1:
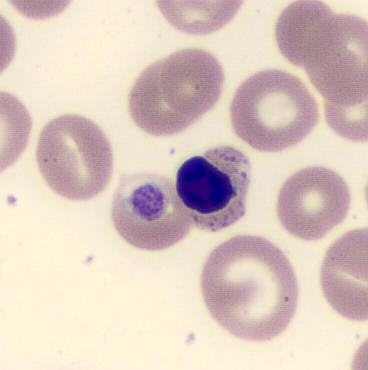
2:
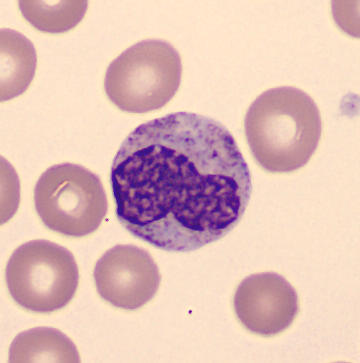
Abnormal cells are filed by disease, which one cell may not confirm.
Cells from blood smears; they may come from different patients.
1: erythroblast
2: metamyelocyte